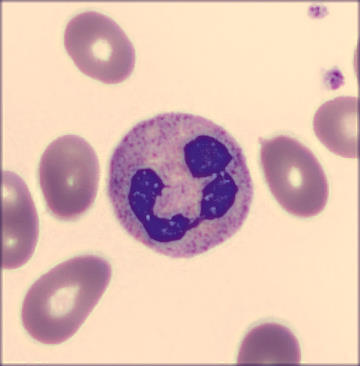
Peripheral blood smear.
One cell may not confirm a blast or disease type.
The cell is a neutrophil.